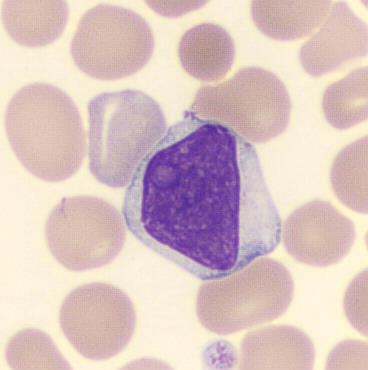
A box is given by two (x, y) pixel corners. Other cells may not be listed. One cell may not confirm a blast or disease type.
Microscope photo of a blood film.
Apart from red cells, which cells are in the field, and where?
Hyperbasophilic/activated lymphocyte: (120, 109)-(278, 282)